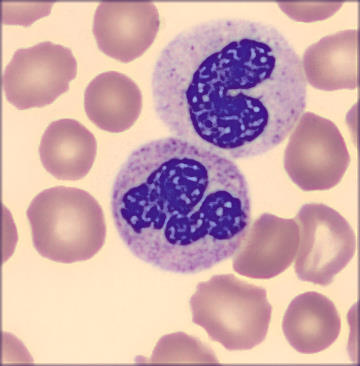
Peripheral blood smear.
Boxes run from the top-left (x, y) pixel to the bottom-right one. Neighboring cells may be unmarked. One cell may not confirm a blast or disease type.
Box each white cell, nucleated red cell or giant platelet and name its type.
Neutrophil: (108, 135) to (251, 277)
Neutrophil: (149, 13) to (307, 161)